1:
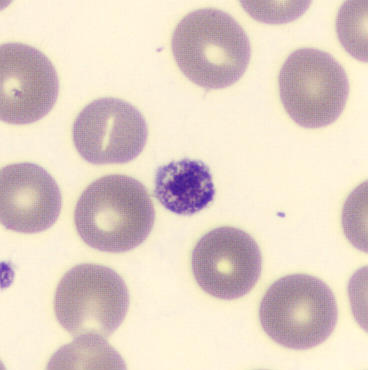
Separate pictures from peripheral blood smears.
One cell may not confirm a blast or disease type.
Giant platelet.
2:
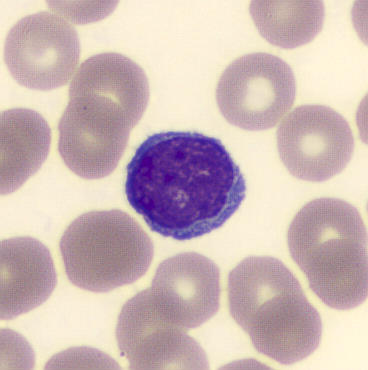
Lymphocyte.